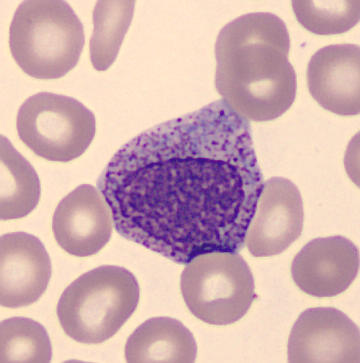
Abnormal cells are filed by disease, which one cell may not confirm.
Blood smear, cell morphology.
Classified as a promyelocyte.